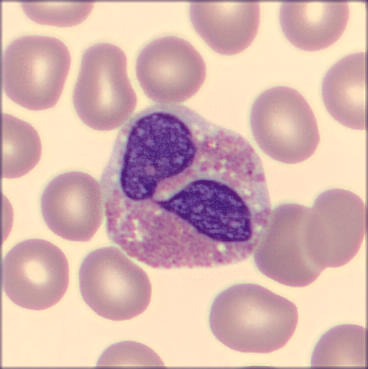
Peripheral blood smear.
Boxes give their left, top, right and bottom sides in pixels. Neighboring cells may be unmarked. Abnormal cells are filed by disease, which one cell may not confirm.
Eosinophil: left=96, top=103, right=270, bottom=270